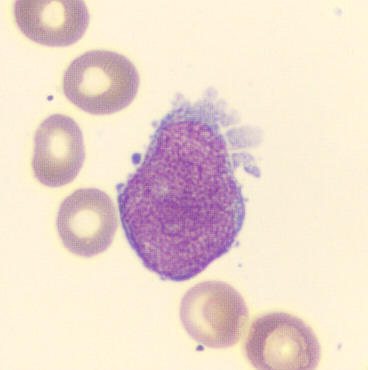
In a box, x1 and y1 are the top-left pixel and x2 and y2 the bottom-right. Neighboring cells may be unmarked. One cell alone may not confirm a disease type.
Peripheral blood smear.
x1=112 y1=97 x2=255 y2=283: acute promyelocytic leukemia (AML-M3) cell